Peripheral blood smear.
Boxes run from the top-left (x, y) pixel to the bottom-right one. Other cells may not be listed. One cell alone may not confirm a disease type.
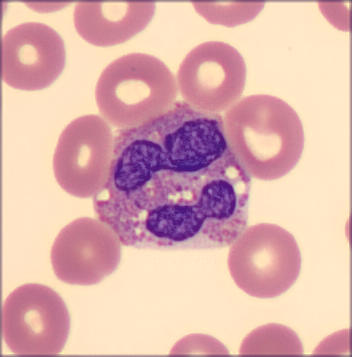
Eosinophil: (95, 100) to (253, 252)